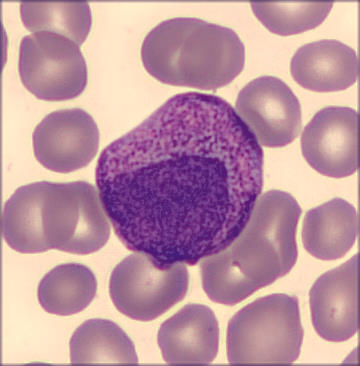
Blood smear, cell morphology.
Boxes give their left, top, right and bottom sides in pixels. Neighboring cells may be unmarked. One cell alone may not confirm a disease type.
Acute promyelocytic leukemia (AML-M3) cell: left=95, top=89, right=265, bottom=269